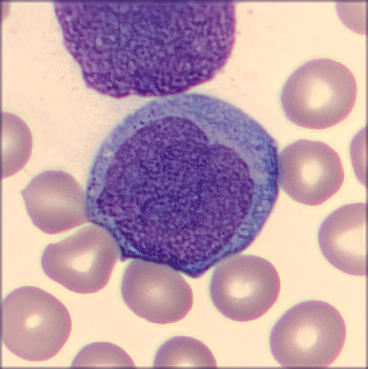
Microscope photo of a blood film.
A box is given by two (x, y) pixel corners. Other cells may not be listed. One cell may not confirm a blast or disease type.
(49, 5)-(233, 87): lysed cell
(83, 90)-(278, 278): monoblast